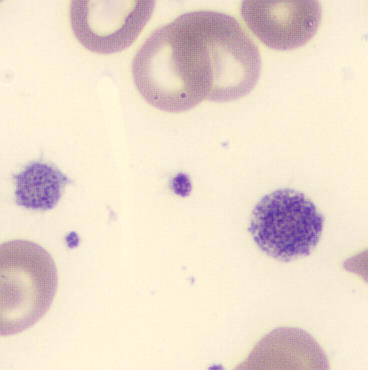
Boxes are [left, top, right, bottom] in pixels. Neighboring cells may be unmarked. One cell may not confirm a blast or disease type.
Microscope photo of a blood film.
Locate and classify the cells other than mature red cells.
Giant platelet: [245, 187, 326, 262]